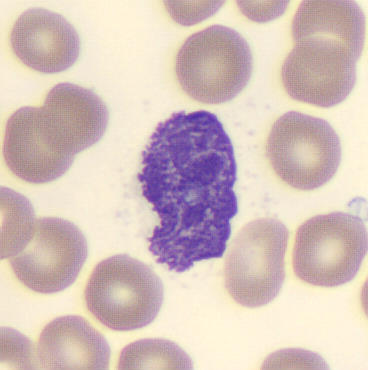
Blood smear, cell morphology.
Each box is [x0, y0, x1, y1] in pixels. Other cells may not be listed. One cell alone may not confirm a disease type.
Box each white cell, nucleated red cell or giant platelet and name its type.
Lysed cell: [134, 107, 242, 274]